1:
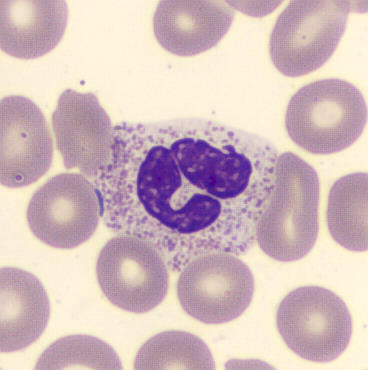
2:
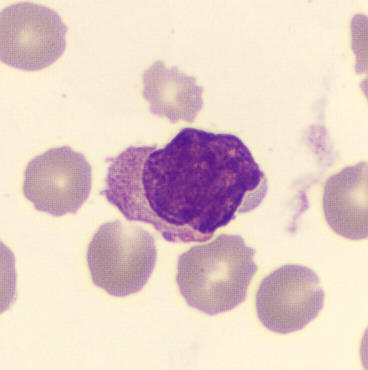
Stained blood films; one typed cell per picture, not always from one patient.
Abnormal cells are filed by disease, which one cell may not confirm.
1: neutrophil
2: acute promyelocytic leukemia (AML-M3) cell